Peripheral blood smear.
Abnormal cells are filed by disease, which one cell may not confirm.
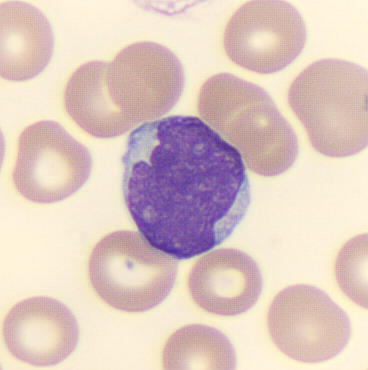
Cell type: lymphoblast.